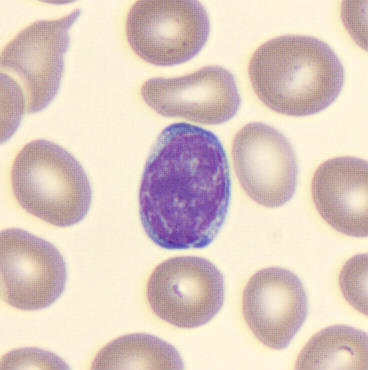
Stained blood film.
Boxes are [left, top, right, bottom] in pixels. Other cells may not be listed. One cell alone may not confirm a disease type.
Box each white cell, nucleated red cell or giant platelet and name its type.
Chronic lymphocytic leukemia cell: [133, 119, 237, 254]